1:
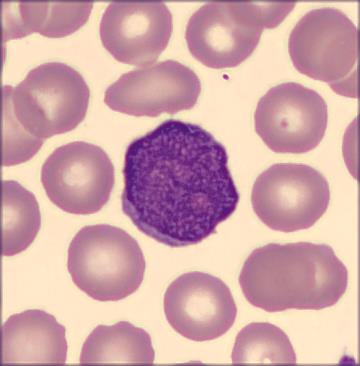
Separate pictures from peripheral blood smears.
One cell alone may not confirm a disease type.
Mantle cell lymphoma cell.
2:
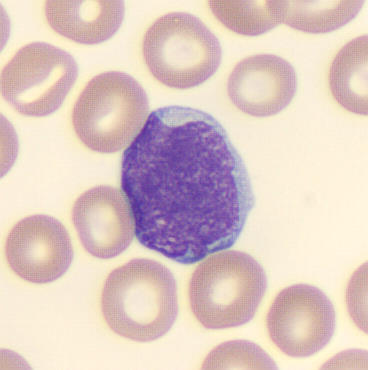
Lymphoblast.
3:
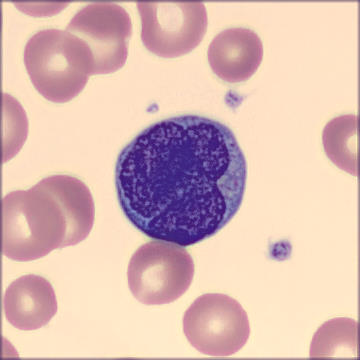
Acute promyelocytic leukemia (AML-M3) cell.
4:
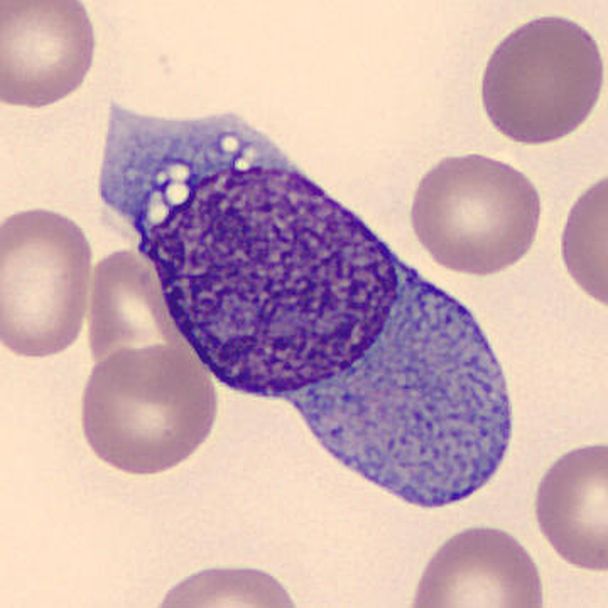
Myeloblast.
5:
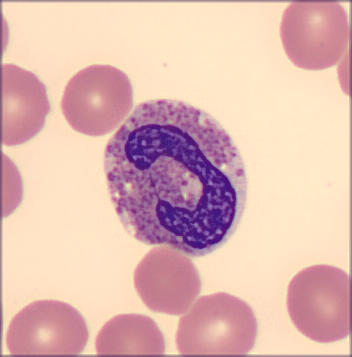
Eosinophil.
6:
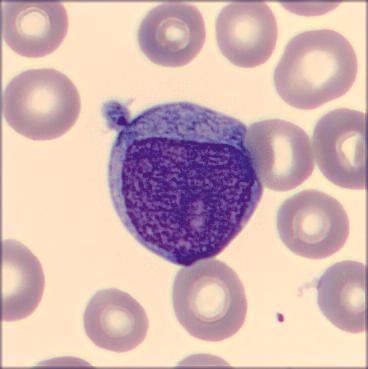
Myeloblast.
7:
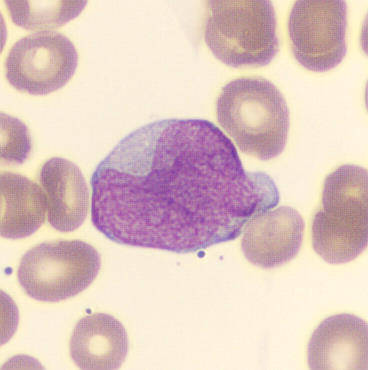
Acute promyelocytic leukemia (AML-M3) cell.
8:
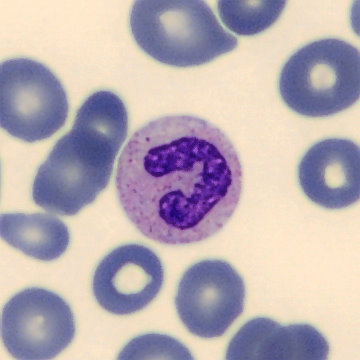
Neutrophil.